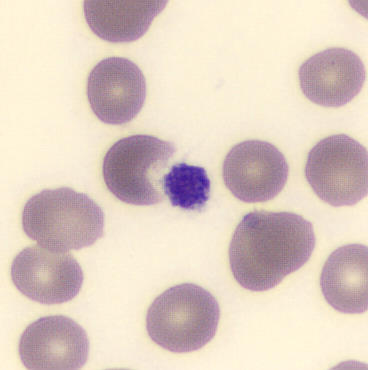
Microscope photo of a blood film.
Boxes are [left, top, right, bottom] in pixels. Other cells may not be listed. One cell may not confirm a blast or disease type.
Giant platelet: [163, 162, 213, 212]